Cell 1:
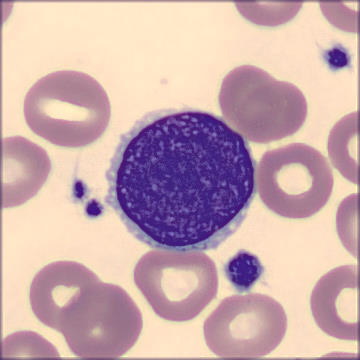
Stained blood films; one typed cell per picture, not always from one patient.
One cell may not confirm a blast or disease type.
Sézary cell.
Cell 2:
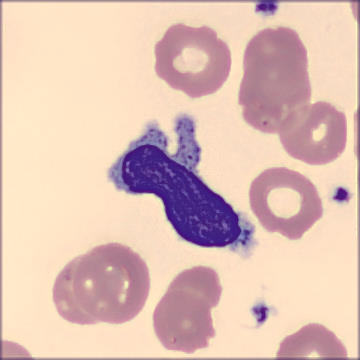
Large granular lymphocyte.